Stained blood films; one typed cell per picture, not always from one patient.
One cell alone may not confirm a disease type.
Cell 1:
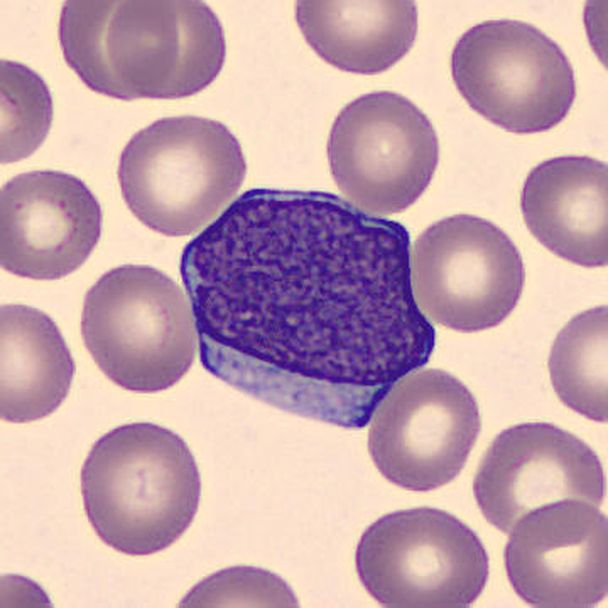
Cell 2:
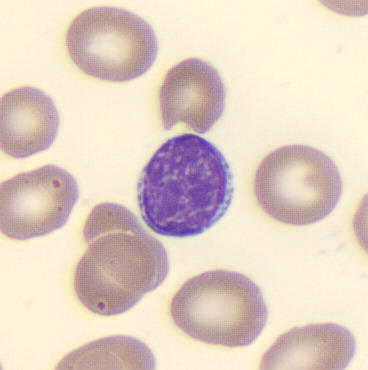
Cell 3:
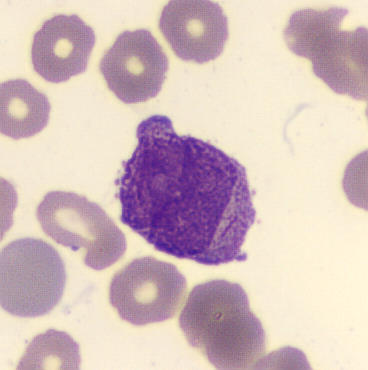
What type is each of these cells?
Cell 1: myeloblast
Cell 2: chronic lymphocytic leukemia cell
Cell 3: acute promyelocytic leukemia (AML-M3) cell